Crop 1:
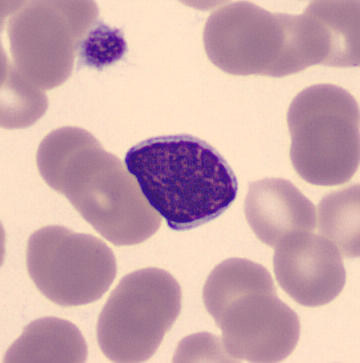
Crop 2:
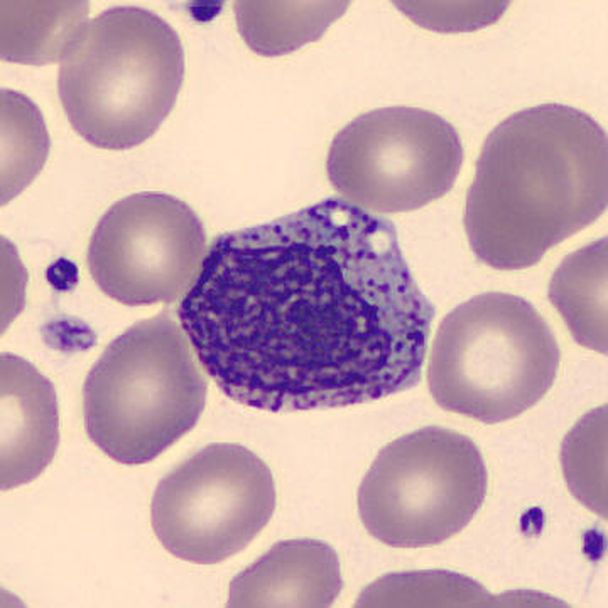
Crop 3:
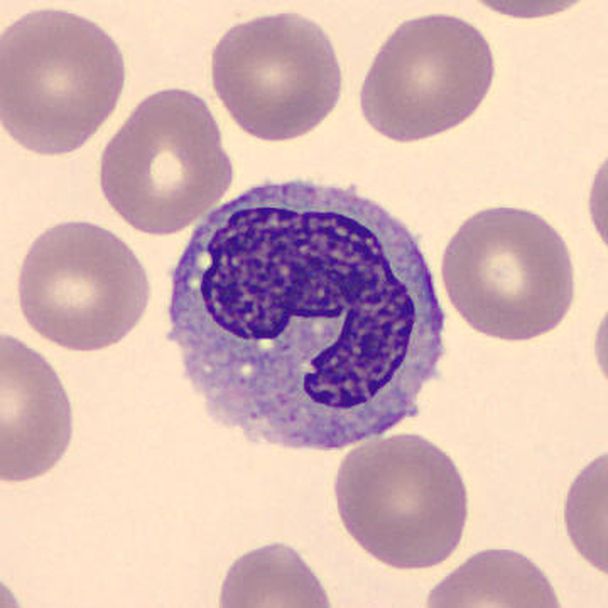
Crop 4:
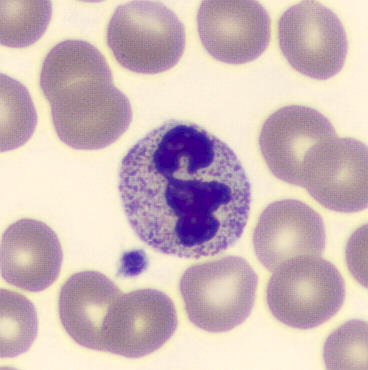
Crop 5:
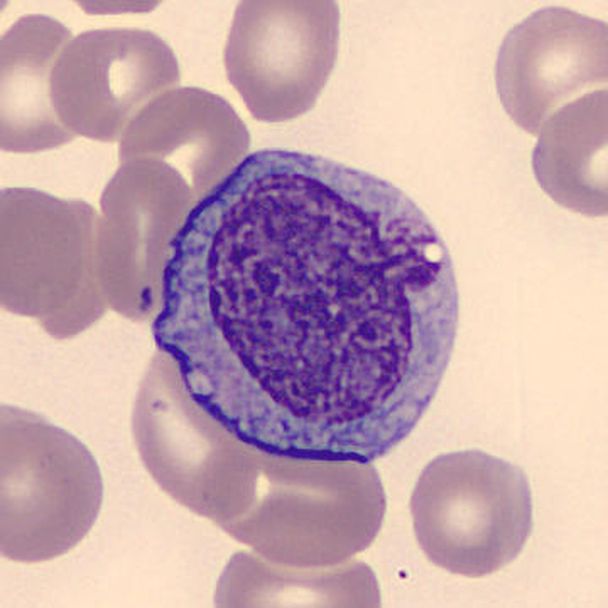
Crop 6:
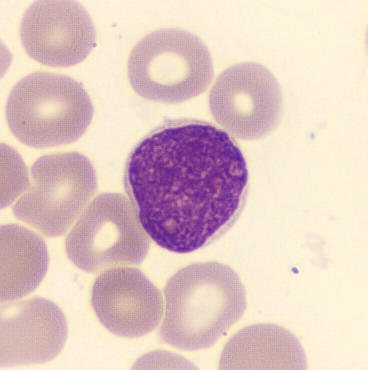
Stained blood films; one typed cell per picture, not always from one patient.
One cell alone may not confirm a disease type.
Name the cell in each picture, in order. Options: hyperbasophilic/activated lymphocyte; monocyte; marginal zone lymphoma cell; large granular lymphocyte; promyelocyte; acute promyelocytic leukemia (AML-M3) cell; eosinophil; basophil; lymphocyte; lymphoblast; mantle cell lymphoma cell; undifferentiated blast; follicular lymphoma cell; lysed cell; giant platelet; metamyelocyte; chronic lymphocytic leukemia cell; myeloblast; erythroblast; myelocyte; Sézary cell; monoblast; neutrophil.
Crop 1: chronic lymphocytic leukemia cell
Crop 2: myelocyte
Crop 3: monocyte
Crop 4: neutrophil
Crop 5: monoblast
Crop 6: myeloblast